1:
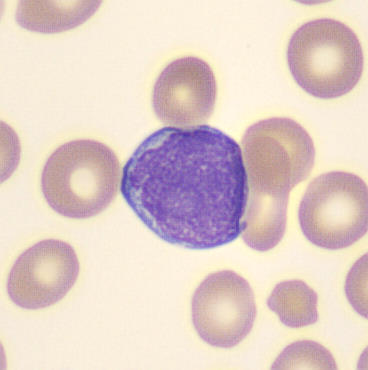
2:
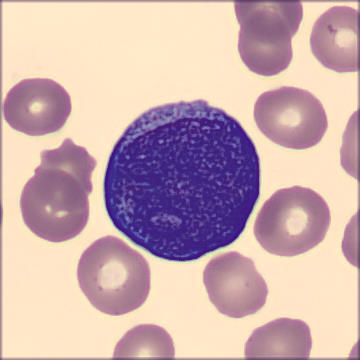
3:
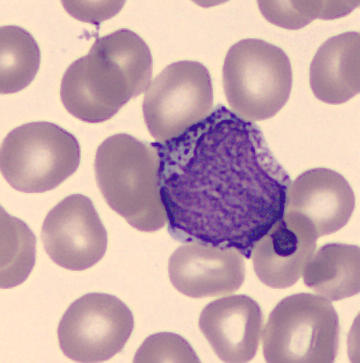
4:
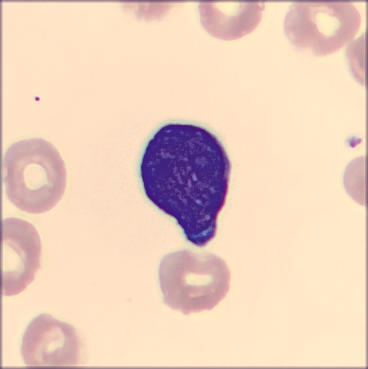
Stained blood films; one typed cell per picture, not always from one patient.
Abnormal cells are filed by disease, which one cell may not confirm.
1: undifferentiated blast
2: acute promyelocytic leukemia (AML-M3) cell
3: promyelocyte
4: lymphoblast